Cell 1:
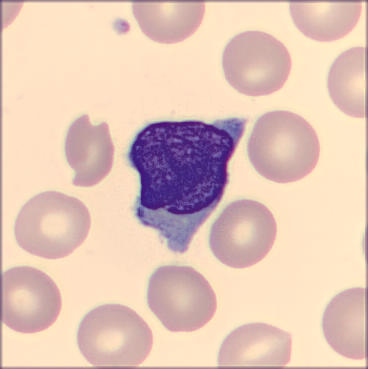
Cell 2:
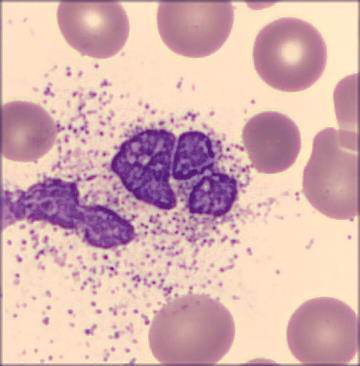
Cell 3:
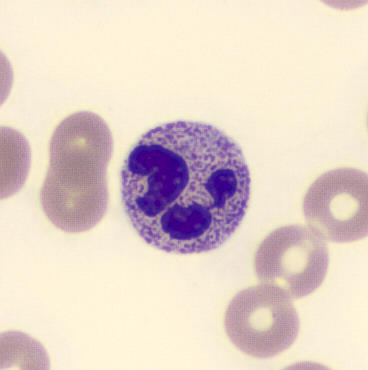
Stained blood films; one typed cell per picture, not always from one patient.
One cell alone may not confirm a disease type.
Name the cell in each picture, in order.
Cell 1: Sézary cell
Cell 2: lysed cell
Cell 3: neutrophil